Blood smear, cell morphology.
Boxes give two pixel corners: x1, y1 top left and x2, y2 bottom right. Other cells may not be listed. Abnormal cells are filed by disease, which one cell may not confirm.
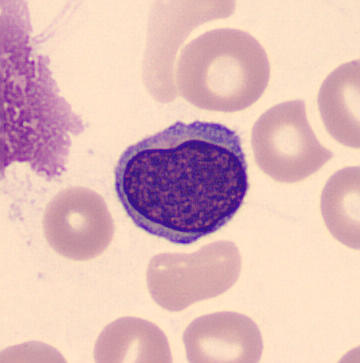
x1=114 y1=116 x2=250 y2=245: marginal zone lymphoma cell